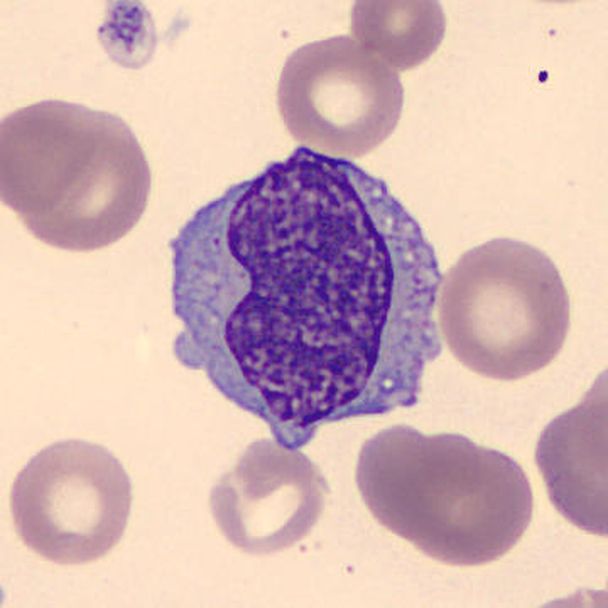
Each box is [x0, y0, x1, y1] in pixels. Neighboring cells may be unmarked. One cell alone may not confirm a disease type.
Blood smear, cell morphology.
Monoblast: [166, 143, 445, 445]